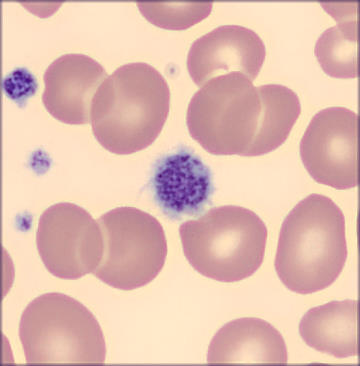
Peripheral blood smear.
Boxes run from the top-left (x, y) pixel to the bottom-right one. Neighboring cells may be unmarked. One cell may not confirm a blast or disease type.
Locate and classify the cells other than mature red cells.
Giant platelet: (131, 146) to (221, 222)